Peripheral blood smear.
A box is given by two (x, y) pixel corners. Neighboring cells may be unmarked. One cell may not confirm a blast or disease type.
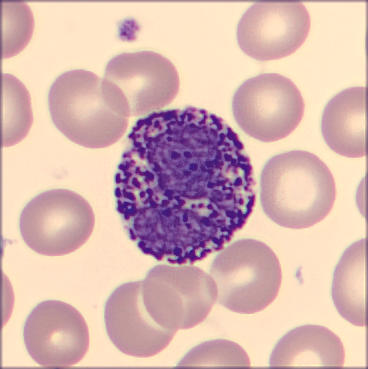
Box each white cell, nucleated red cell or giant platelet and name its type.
Basophil: (112, 105)-(256, 265)